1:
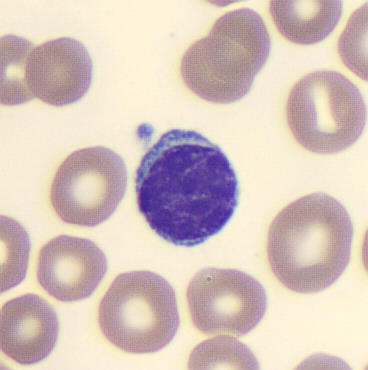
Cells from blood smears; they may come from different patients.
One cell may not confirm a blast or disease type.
Chronic lymphocytic leukemia cell.
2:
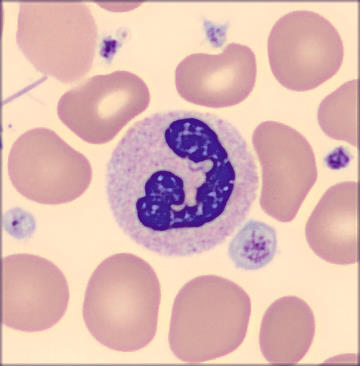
Neutrophil.